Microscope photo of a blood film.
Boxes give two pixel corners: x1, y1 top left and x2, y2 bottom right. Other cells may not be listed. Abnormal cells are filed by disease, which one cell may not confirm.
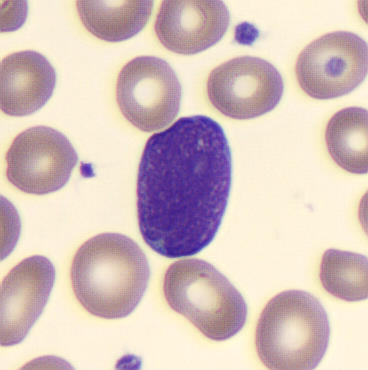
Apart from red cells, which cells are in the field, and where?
Lymphoblast: x1=132 y1=112 x2=239 y2=260